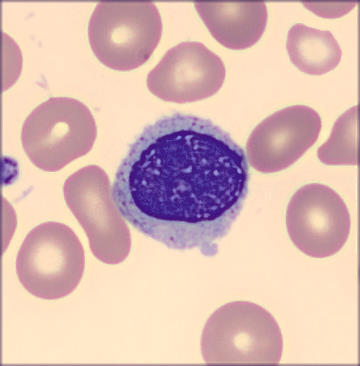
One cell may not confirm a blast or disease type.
Microscope photo of a blood film.
The cell is a lymphocyte.